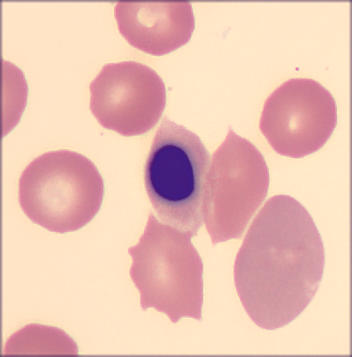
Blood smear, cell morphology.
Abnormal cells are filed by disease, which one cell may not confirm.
Erythroblast.